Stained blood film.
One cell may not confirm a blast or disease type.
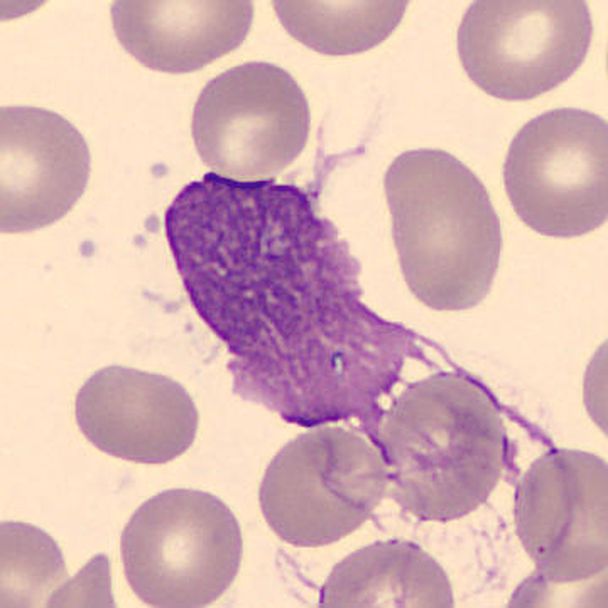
Lysed cell.